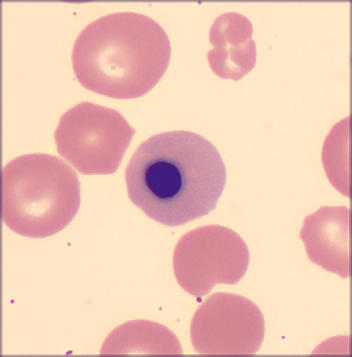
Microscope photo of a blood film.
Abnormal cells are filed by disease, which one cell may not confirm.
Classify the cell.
Erythroblast.